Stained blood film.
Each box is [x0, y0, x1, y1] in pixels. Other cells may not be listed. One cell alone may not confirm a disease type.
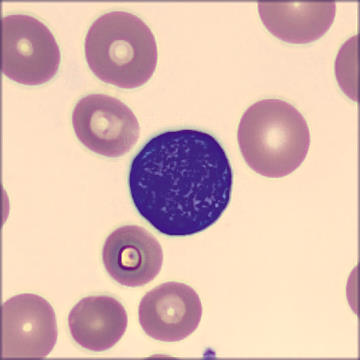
[127, 124, 235, 237]: lymphoblast